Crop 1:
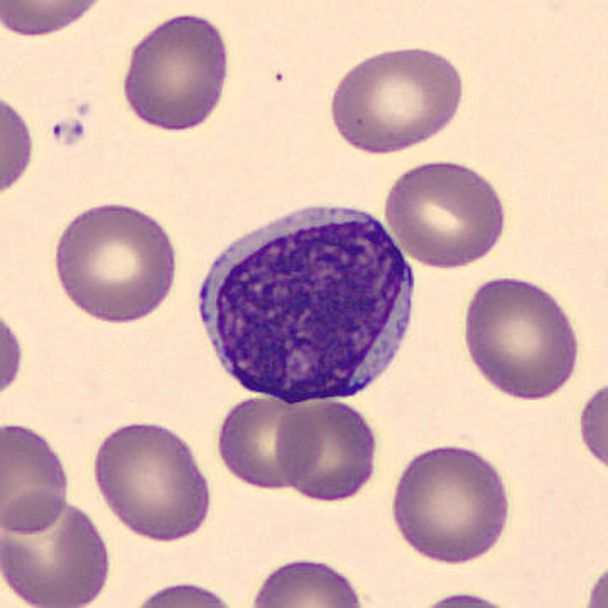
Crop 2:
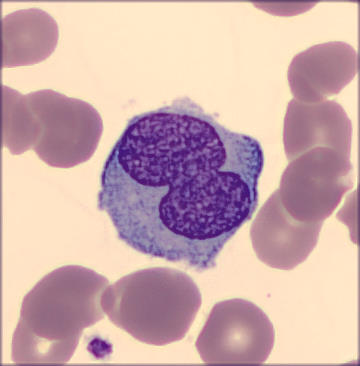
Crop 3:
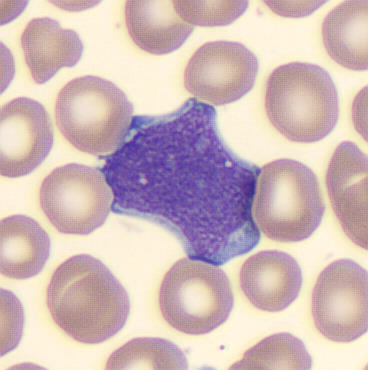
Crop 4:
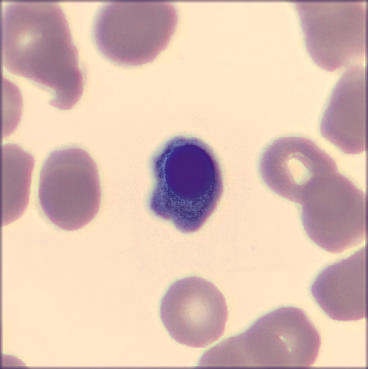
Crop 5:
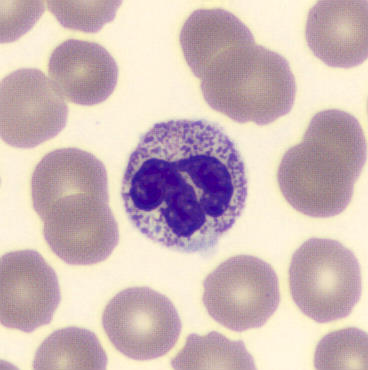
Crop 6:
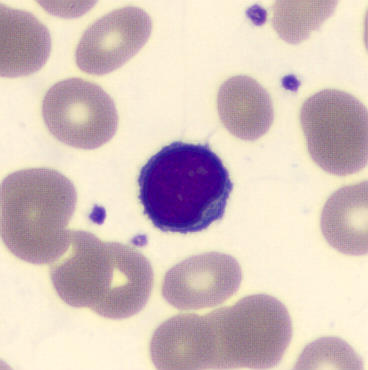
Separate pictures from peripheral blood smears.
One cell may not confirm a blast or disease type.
Crop 1: marginal zone lymphoma cell
Crop 2: monocyte
Crop 3: mantle cell lymphoma cell
Crop 4: erythroblast
Crop 5: neutrophil
Crop 6: lymphocyte